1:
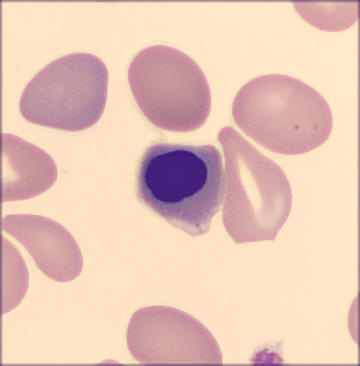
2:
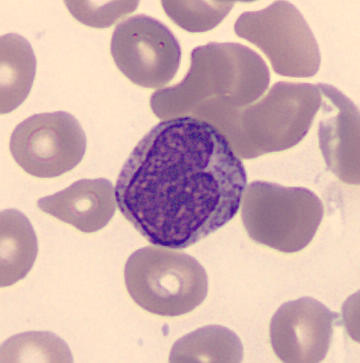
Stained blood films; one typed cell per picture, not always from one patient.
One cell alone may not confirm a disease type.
1: erythroblast
2: metamyelocyte